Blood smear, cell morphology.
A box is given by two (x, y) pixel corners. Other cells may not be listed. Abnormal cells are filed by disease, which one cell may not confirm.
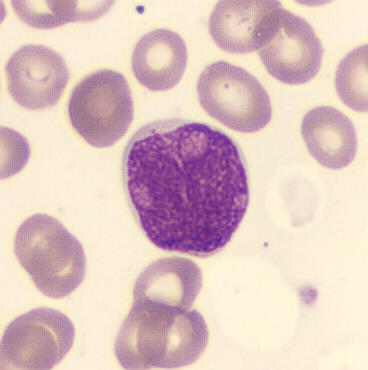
Lymphoblast: (121, 116)-(253, 259)